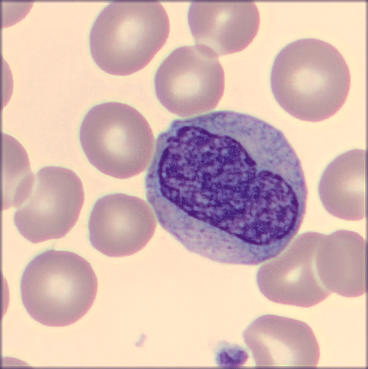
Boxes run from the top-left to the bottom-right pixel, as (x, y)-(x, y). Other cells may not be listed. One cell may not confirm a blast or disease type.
Peripheral blood smear.
Monocyte: (142, 108)-(309, 266)